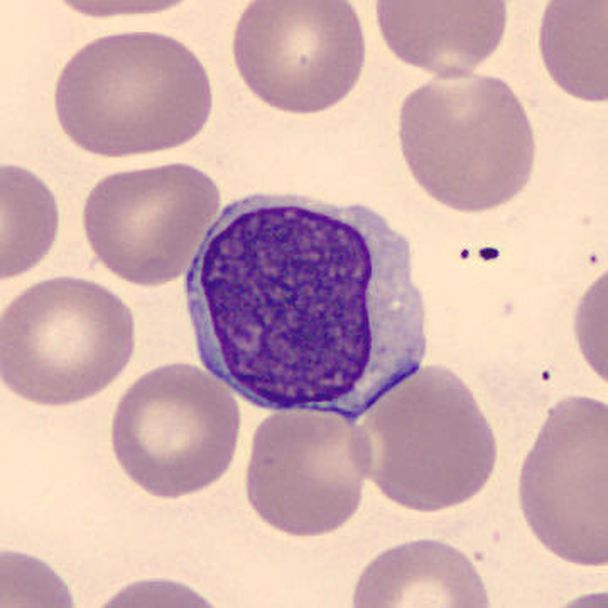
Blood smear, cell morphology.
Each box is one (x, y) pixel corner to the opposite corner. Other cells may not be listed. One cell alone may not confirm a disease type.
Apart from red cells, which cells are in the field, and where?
Marginal zone lymphoma cell: (185, 192) to (424, 419)